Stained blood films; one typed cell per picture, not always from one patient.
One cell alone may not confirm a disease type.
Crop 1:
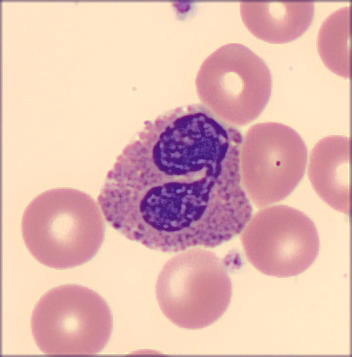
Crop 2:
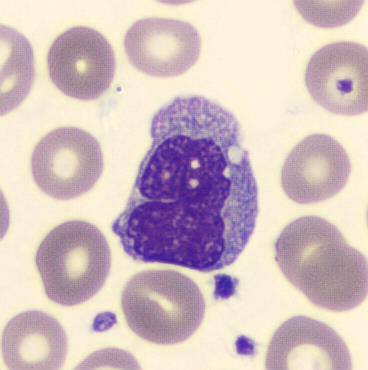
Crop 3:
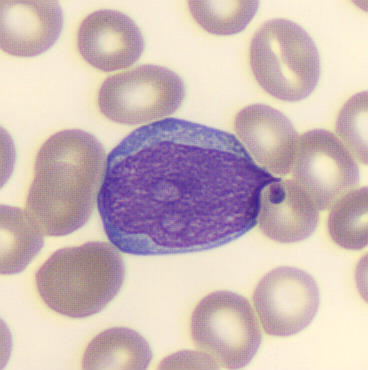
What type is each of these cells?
Crop 1: eosinophil
Crop 2: monocyte
Crop 3: undifferentiated blast